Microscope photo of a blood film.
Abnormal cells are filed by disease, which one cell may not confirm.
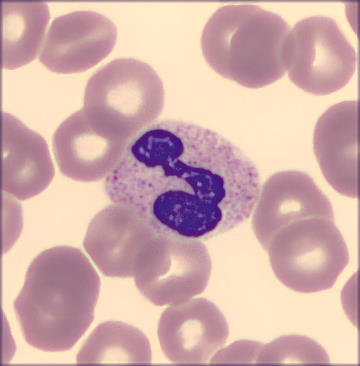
Neutrophil.